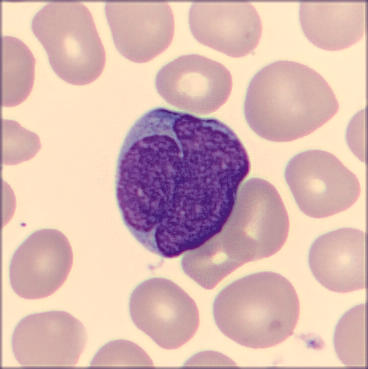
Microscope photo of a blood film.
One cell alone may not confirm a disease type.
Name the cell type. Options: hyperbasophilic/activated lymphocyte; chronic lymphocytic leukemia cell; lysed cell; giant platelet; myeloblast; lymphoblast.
Lymphoblast.